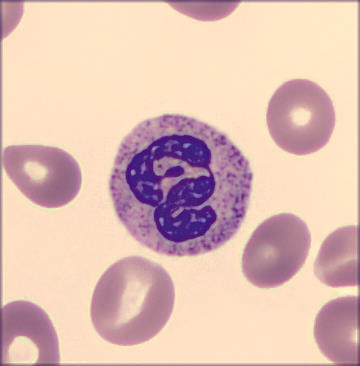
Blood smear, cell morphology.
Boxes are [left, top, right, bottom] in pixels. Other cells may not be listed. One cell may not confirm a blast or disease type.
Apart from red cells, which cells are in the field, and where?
Neutrophil: [107, 112, 253, 261]